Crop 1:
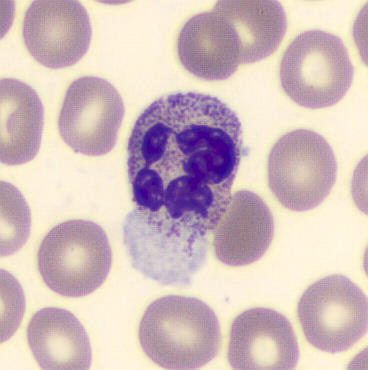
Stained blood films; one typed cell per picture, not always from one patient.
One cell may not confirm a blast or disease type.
Neutrophil.
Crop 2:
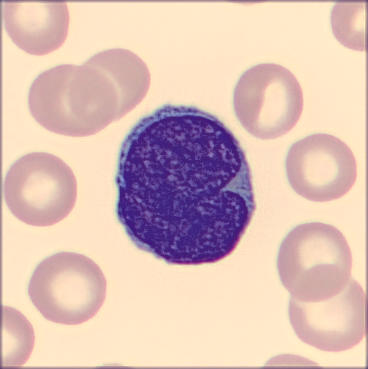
Sézary cell.
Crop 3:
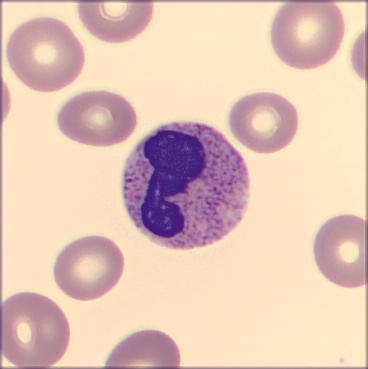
Neutrophil.
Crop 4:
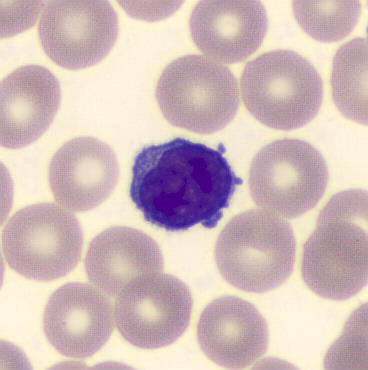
Lymphocyte.
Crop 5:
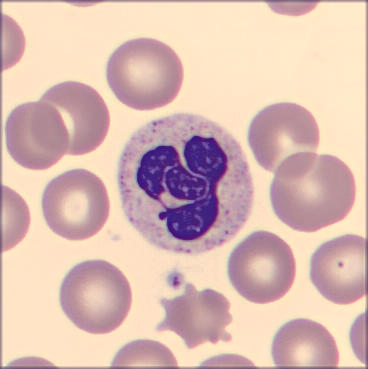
Neutrophil.
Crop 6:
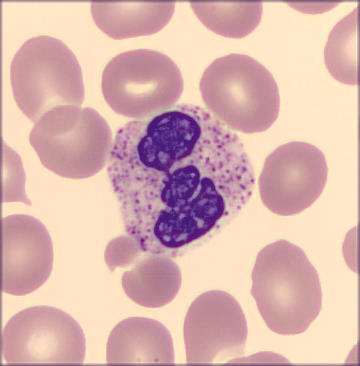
Neutrophil.